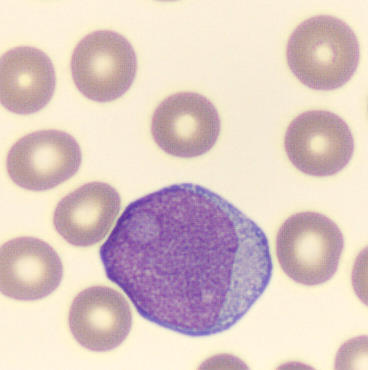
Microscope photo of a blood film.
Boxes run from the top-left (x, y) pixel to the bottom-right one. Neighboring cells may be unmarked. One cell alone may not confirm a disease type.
(97, 180) to (274, 338): undifferentiated blast